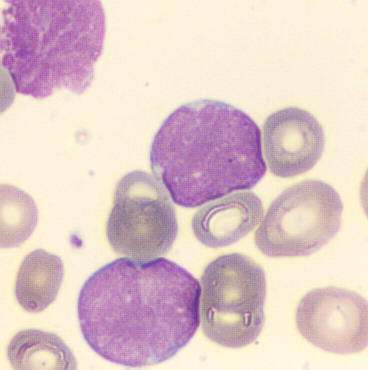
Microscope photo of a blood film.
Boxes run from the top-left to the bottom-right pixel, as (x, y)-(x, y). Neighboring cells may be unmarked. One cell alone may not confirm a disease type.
Lymphoblast: (75, 251)-(203, 369)
Lymphoblast: (147, 96)-(267, 209)